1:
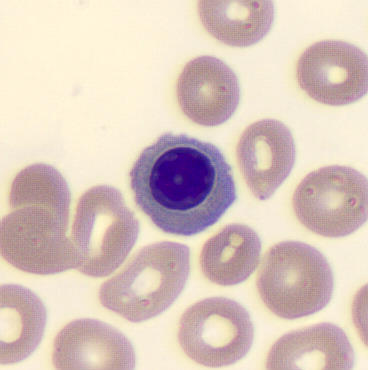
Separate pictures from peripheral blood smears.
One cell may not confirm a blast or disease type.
Erythroblast.
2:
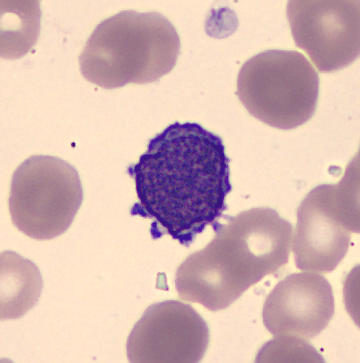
Acute promyelocytic leukemia (AML-M3) cell.
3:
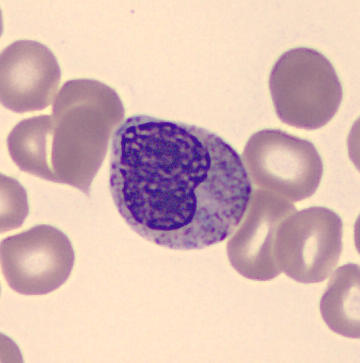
Metamyelocyte.
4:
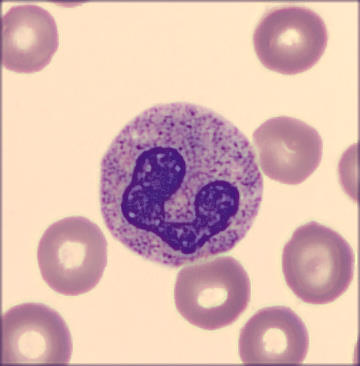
Neutrophil.
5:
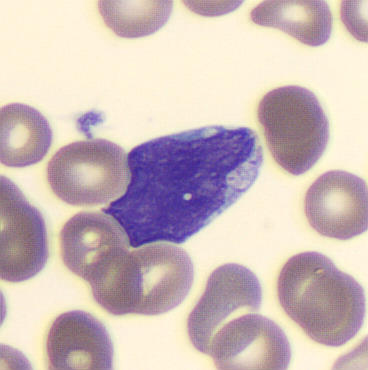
Myeloblast.
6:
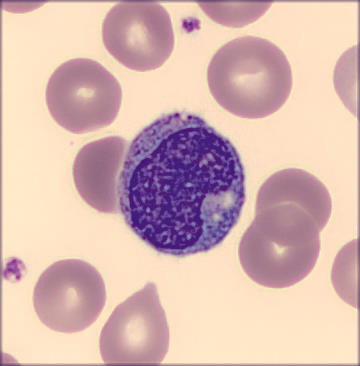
Monocyte.